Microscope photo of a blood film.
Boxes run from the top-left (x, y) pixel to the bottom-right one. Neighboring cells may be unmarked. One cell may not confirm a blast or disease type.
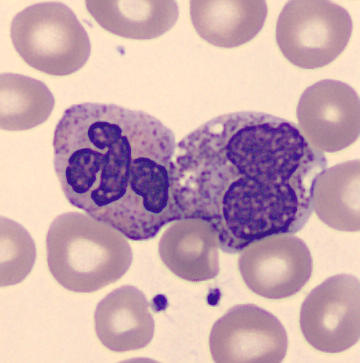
(170, 106) to (323, 253): metamyelocyte